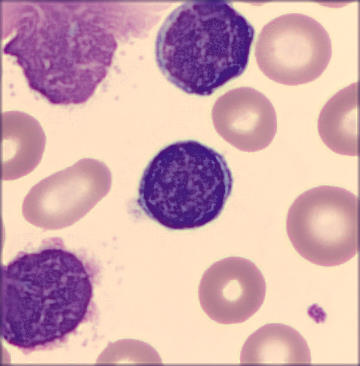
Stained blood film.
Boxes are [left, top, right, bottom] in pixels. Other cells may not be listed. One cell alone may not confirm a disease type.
3 cells are marked: chronic lymphocytic leukemia cell (3).
Chronic lymphocytic leukemia cell: [4, 0, 130, 101]
Chronic lymphocytic leukemia cell: [137, 136, 232, 231]
Chronic lymphocytic leukemia cell: [153, 0, 253, 97]